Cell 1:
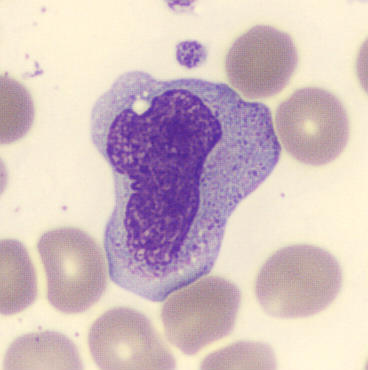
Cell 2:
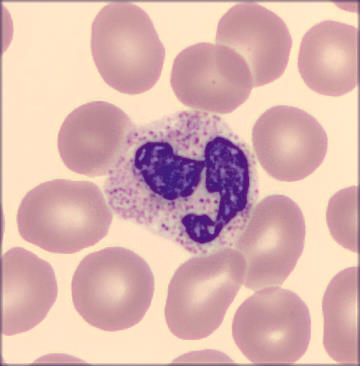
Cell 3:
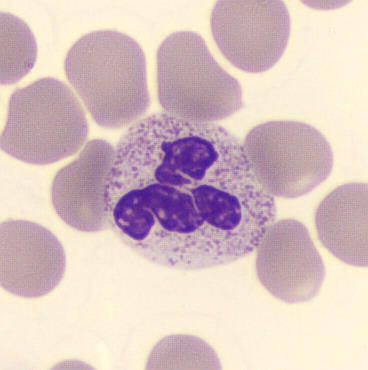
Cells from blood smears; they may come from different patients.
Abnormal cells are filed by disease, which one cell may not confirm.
Cell 1: monocyte
Cell 2: neutrophil
Cell 3: neutrophil